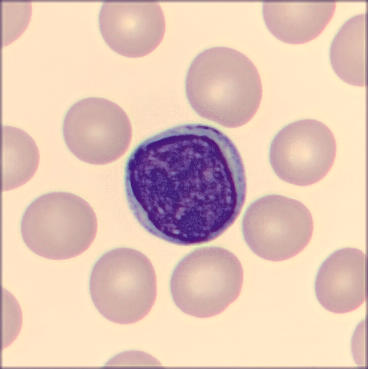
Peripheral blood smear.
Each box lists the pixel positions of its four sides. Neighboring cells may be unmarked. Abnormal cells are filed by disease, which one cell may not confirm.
Chronic lymphocytic leukemia cell: left=122, top=122, right=248, bottom=247